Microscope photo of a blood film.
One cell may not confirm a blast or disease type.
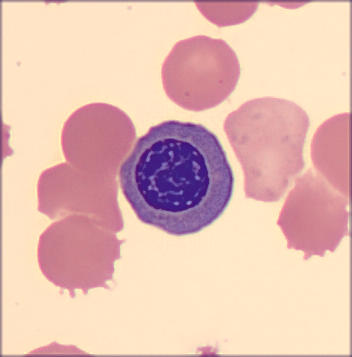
Classified as an erythroblast.